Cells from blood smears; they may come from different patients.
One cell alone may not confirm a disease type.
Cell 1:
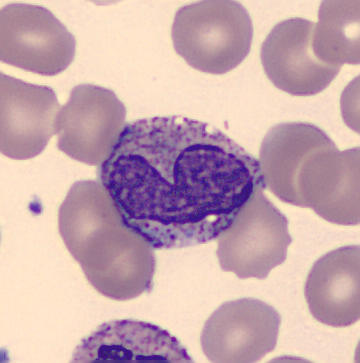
Metamyelocyte.
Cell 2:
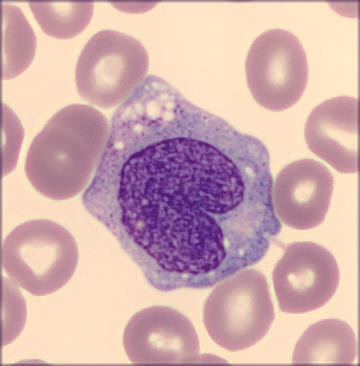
Monocyte.